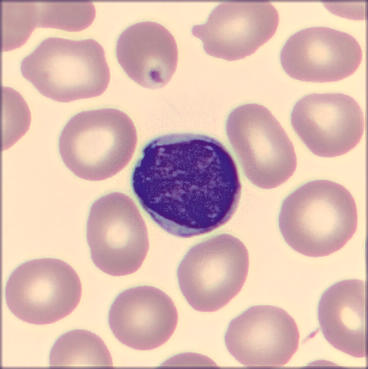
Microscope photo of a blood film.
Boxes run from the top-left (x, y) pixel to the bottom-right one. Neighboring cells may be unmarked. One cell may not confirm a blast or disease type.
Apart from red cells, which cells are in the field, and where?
Chronic lymphocytic leukemia cell: (129, 130) to (241, 239)